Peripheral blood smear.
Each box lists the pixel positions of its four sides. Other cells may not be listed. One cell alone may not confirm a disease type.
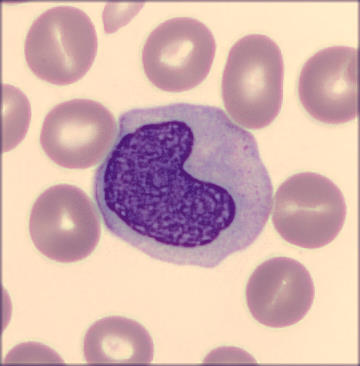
left=90, top=100, right=273, bottom=270: monocyte